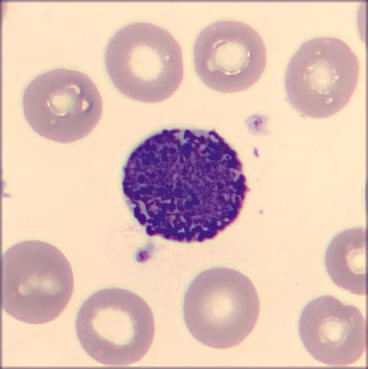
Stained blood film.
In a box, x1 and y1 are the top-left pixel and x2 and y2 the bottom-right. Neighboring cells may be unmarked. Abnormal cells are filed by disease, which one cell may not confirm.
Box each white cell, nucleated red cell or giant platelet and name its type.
Basophil: x1=121 y1=123 x2=248 y2=245